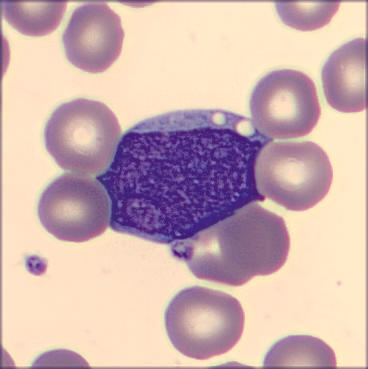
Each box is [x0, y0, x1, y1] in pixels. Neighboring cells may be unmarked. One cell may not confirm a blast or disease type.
Microscope photo of a blood film.
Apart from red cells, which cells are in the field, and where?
Lymphoblast: [97, 105, 264, 249]